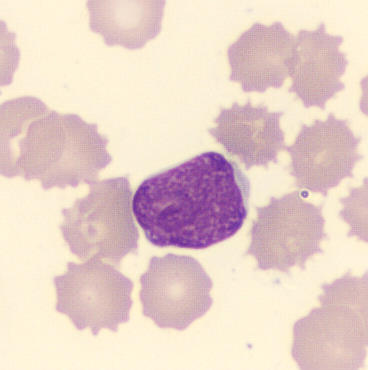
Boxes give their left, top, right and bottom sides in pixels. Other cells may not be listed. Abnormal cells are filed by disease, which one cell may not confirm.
Peripheral blood smear.
Undifferentiated blast: left=130, top=148, right=251, bottom=252